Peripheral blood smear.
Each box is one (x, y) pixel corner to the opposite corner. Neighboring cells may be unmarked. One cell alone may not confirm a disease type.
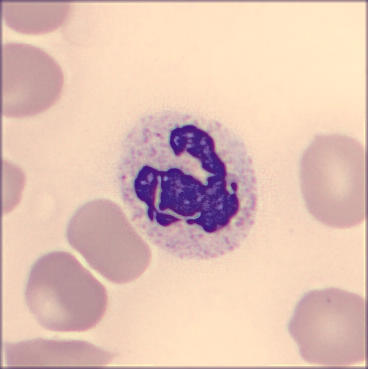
(116, 107) to (258, 263): neutrophil